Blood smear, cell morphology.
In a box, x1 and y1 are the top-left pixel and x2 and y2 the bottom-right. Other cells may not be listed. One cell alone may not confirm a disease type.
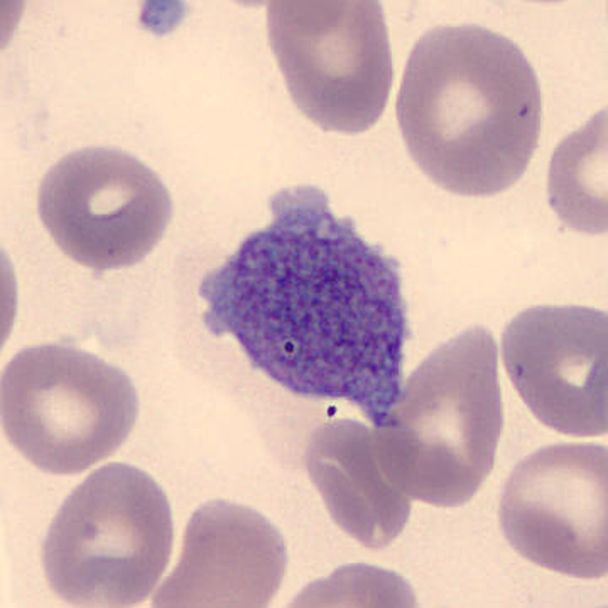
Giant platelet: x1=199 y1=187 x2=410 y2=440